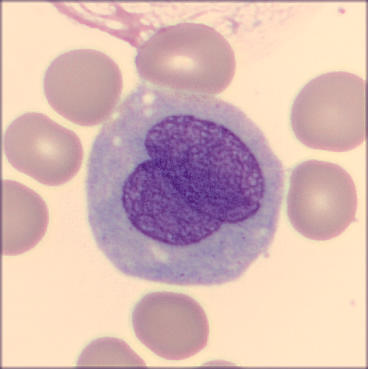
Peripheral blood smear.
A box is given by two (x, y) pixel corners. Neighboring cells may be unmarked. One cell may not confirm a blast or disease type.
(83, 85)-(281, 292): monocyte